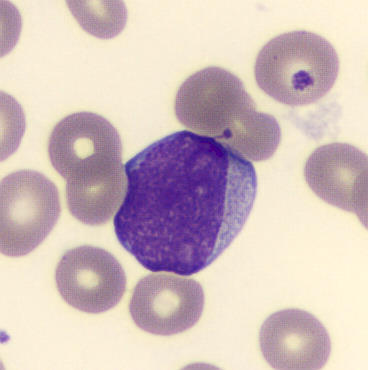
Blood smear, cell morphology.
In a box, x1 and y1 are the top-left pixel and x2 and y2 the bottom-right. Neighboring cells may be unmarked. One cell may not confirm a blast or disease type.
Myeloblast: x1=110 y1=127 x2=259 y2=279